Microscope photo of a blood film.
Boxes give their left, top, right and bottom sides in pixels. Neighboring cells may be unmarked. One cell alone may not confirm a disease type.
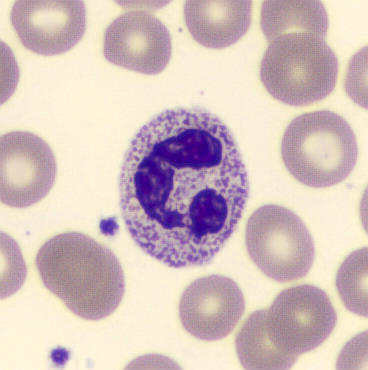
Neutrophil: left=115, top=105, right=253, bottom=269